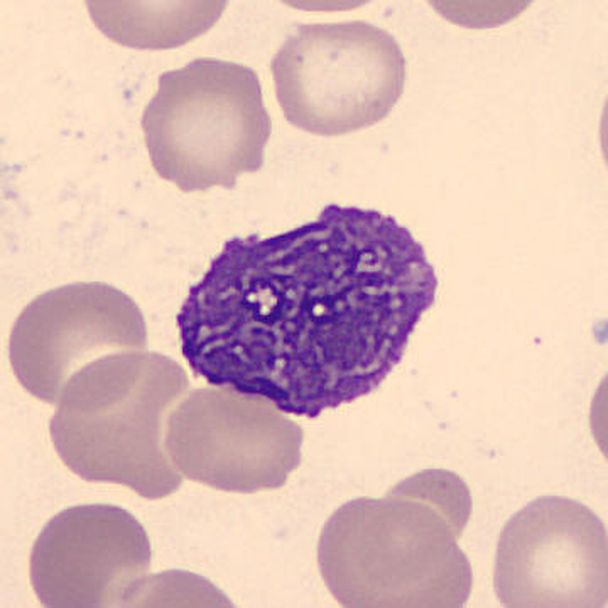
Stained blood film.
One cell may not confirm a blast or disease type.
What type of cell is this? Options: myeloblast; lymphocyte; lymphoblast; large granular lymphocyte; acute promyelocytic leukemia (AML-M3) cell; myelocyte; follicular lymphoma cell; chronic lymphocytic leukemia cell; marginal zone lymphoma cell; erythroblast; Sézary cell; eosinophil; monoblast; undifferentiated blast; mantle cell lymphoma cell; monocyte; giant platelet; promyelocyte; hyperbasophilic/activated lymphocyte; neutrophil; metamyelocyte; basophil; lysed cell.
Lysed cell.